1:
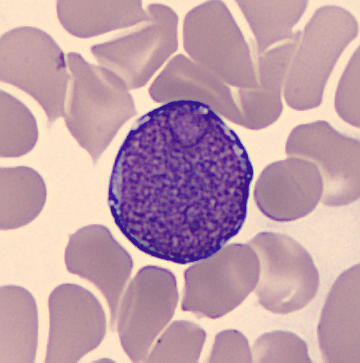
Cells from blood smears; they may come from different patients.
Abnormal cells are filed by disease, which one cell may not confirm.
Myeloblast.
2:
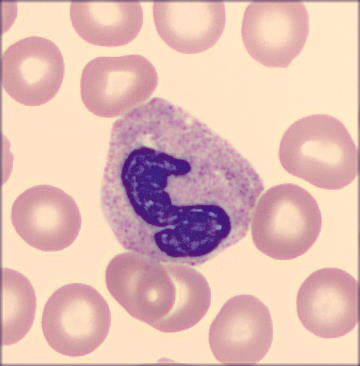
Neutrophil.